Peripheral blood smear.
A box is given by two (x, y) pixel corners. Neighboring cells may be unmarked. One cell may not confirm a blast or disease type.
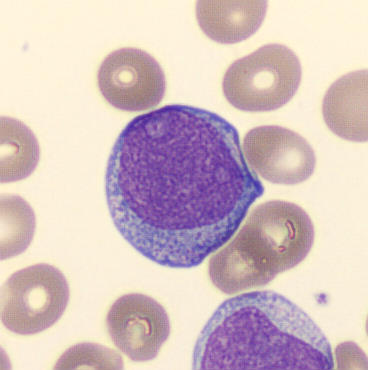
(99, 101)-(263, 272): monoblast
(194, 292)-(320, 370): monoblast